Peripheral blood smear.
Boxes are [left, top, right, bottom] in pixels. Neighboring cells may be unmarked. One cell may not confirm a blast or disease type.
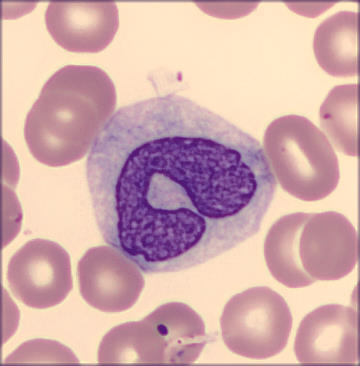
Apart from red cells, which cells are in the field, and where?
Monocyte: [82, 93, 277, 275]